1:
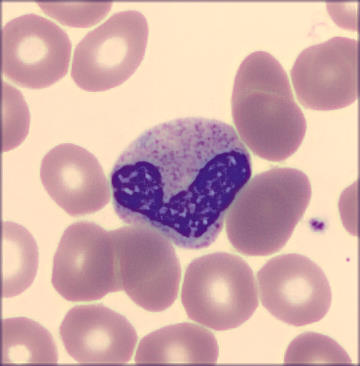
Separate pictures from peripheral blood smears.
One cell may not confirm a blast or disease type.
Neutrophil.
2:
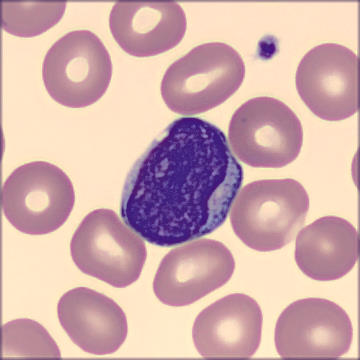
Chronic lymphocytic leukemia cell.
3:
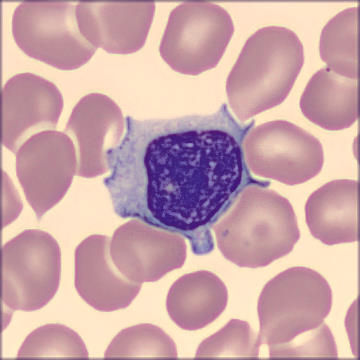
Large granular lymphocyte.